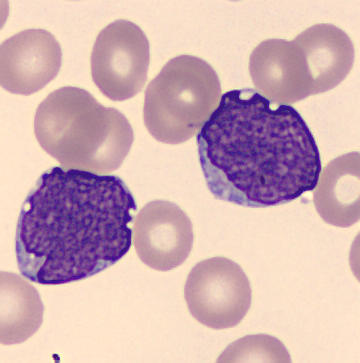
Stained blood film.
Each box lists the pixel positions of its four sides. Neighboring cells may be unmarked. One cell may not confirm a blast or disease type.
Lymphoblast: left=14, top=164, right=134, bottom=286
Lymphoblast: left=195, top=86, right=321, bottom=211